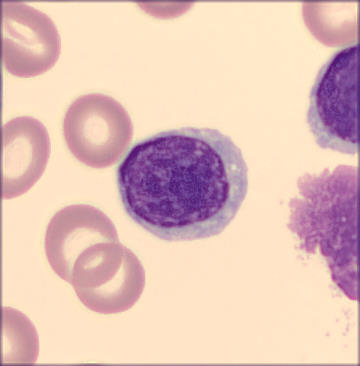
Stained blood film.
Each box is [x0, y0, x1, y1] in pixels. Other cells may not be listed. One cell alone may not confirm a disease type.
[116, 123, 250, 244]: chronic lymphocytic leukemia cell